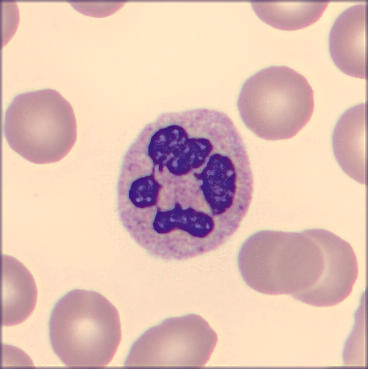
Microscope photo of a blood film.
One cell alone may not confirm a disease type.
Neutrophil.